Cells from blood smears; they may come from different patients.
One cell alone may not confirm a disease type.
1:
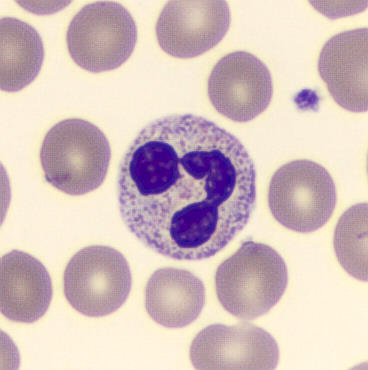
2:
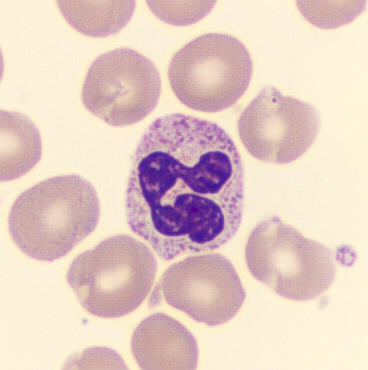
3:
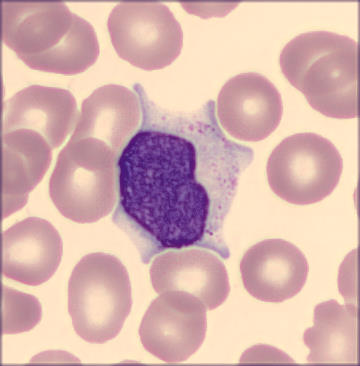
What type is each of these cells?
1: neutrophil
2: neutrophil
3: large granular lymphocyte